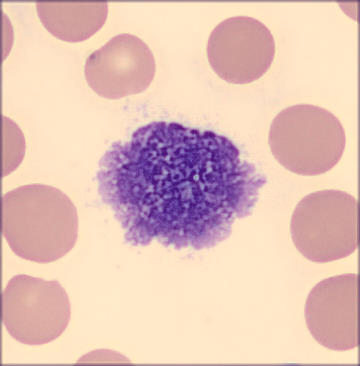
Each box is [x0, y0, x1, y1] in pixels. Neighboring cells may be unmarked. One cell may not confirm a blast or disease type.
Stained blood film.
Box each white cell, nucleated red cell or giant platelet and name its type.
Lysed cell: [94, 115, 261, 256]